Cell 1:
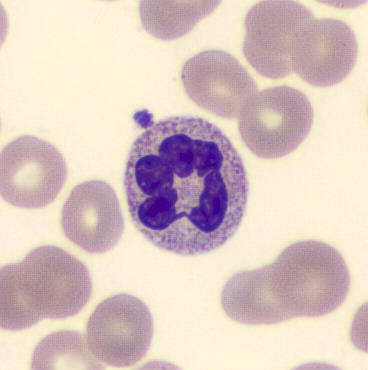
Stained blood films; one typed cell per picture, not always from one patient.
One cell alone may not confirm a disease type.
Neutrophil.
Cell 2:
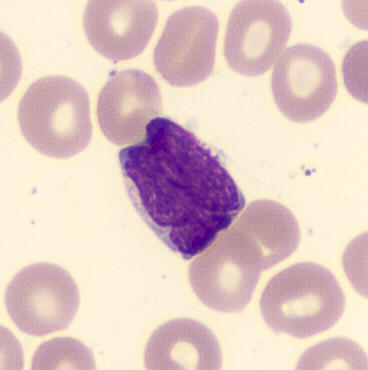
Follicular lymphoma cell.
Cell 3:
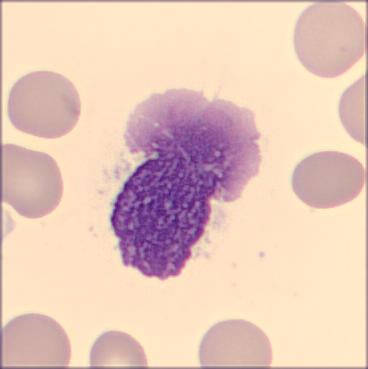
Lysed cell.
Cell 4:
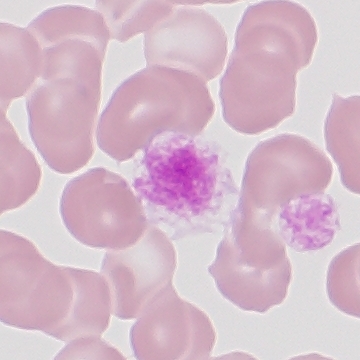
Giant platelet.
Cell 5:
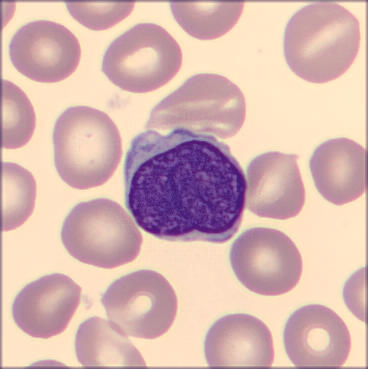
Sézary cell.
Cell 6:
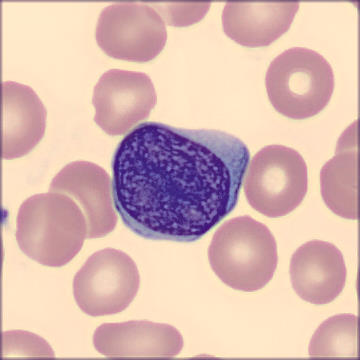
Sézary cell.